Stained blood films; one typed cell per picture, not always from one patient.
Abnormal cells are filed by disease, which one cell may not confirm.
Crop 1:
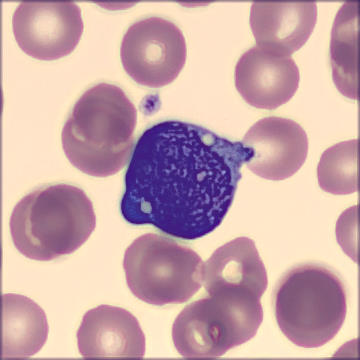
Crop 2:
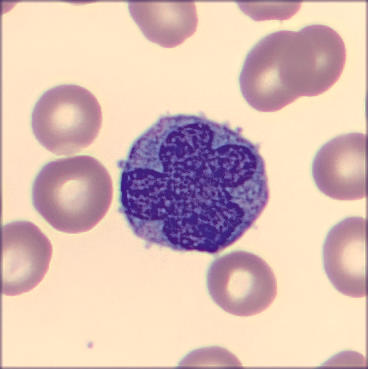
Crop 1: lymphoblast
Crop 2: monocyte